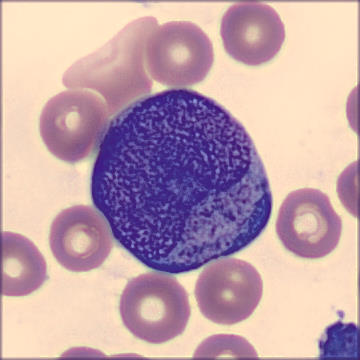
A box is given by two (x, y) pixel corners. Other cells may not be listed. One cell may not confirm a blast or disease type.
Blood smear, cell morphology.
(87, 89)-(275, 272): acute promyelocytic leukemia (AML-M3) cell
(312, 318)-(360, 360): acute promyelocytic leukemia (AML-M3) cell